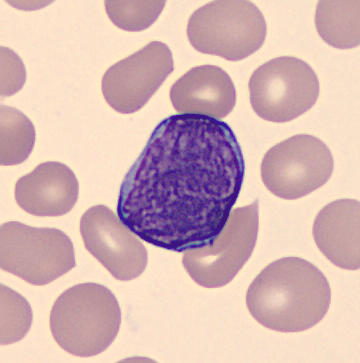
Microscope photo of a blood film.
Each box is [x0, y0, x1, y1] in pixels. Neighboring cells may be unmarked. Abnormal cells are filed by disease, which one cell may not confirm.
Lymphoblast: [115, 112, 248, 253]